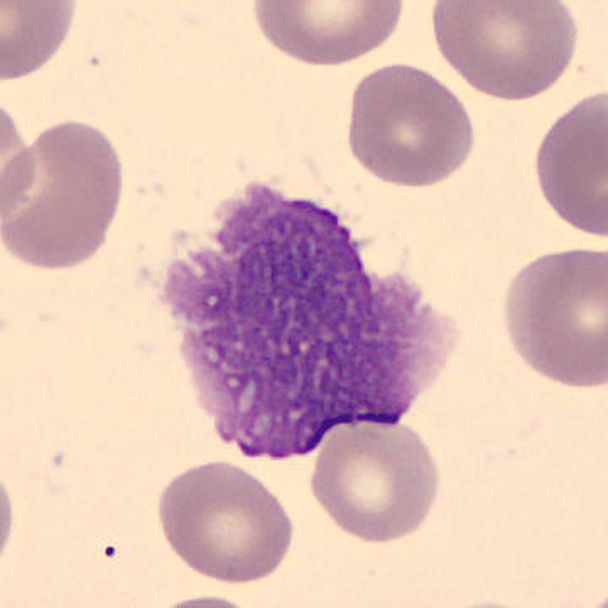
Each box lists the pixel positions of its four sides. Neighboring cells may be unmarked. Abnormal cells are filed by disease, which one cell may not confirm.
Blood smear, cell morphology.
Lysed cell: left=163, top=182, right=450, bottom=460